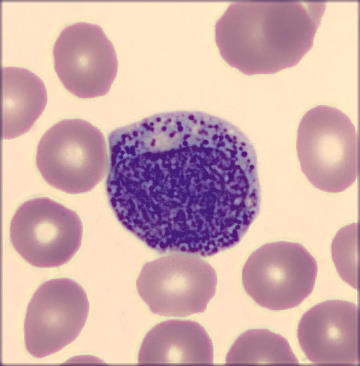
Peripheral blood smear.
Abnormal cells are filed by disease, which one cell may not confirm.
This is a myelocyte.